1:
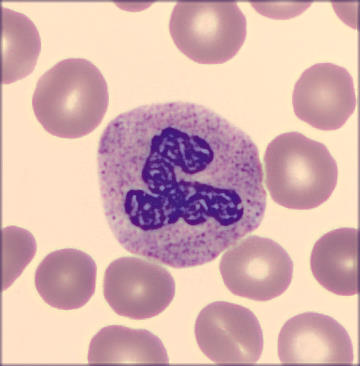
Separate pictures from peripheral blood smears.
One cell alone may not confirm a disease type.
Neutrophil.
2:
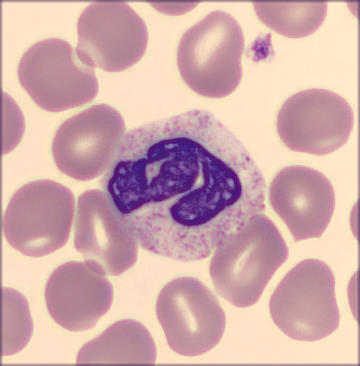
Neutrophil.
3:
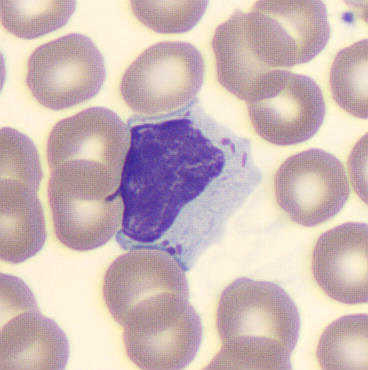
Large granular lymphocyte.